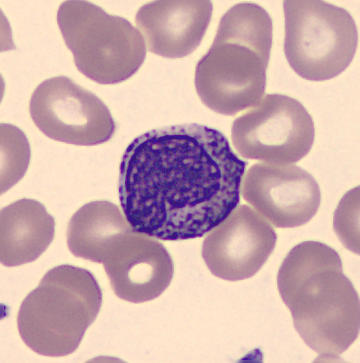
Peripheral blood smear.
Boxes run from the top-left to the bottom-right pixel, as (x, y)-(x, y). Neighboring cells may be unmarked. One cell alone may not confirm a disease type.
Metamyelocyte: (116, 122)-(244, 242)